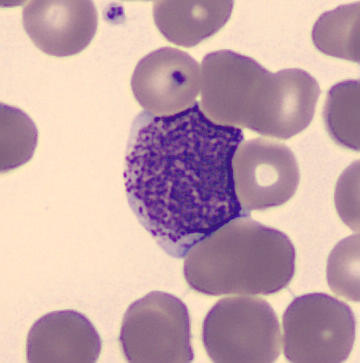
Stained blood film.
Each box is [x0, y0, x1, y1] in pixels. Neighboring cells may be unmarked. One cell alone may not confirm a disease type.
Myelocyte: [121, 101, 246, 258]